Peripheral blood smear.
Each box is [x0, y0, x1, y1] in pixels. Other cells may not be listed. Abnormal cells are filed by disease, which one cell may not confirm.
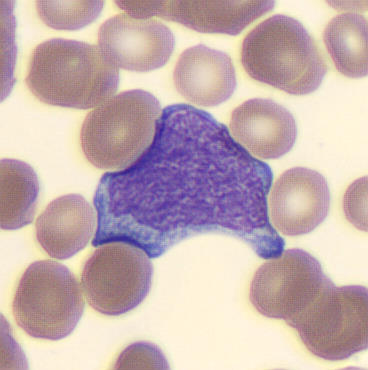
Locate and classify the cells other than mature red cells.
Myeloblast: [89, 101, 275, 260]